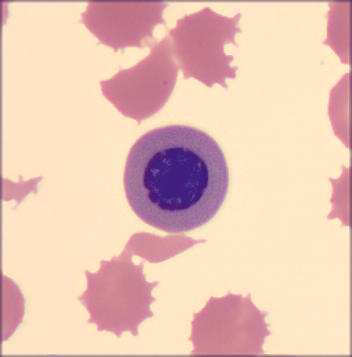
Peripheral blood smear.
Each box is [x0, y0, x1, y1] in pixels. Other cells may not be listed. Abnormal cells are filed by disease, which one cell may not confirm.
[123, 121, 230, 233]: erythroblast